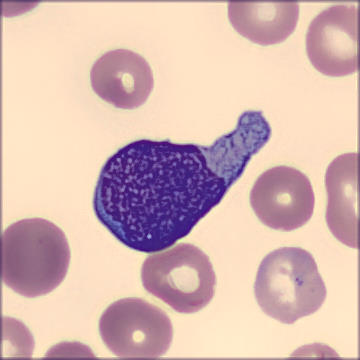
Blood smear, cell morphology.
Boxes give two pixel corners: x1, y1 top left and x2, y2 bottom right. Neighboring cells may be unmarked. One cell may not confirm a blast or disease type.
x1=89 y1=129 x2=266 y2=253: undifferentiated blast